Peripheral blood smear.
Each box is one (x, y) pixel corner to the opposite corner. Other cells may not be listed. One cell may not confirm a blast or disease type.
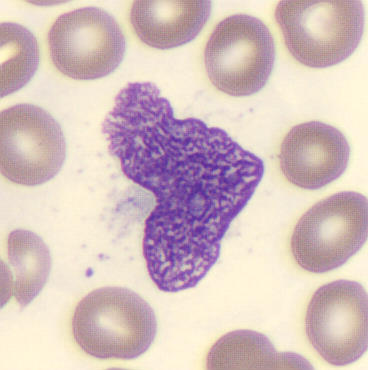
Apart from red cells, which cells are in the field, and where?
Lysed cell: (96, 80) to (265, 297)